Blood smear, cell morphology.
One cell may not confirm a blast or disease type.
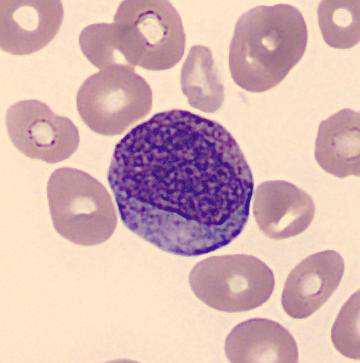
Myelocyte.